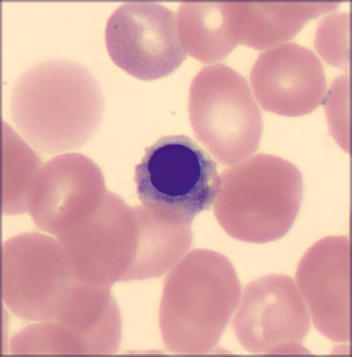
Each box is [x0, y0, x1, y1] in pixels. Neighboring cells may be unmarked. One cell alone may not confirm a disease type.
Stained blood film.
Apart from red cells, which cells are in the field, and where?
Erythroblast: [132, 133, 217, 222]